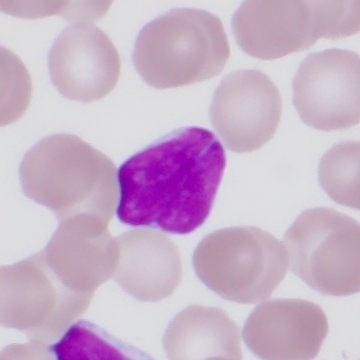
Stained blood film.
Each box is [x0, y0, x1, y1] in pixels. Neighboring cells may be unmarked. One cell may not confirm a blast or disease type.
[114, 121, 227, 234]: follicular lymphoma cell